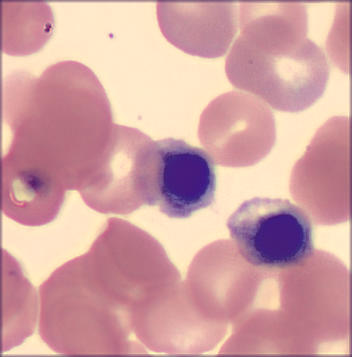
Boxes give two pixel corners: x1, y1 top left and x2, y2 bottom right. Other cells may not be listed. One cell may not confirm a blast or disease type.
Peripheral blood smear.
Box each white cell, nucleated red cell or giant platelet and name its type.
Erythroblast: x1=147 y1=138 x2=218 y2=218
Erythroblast: x1=225 y1=195 x2=314 y2=267